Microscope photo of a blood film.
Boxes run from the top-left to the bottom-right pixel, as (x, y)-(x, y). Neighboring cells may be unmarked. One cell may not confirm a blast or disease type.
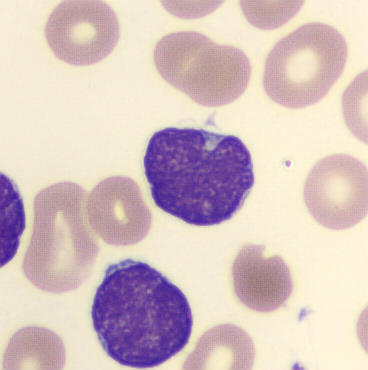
Mantle cell lymphoma cell: (89, 254)-(194, 368)
Mantle cell lymphoma cell: (141, 121)-(256, 228)